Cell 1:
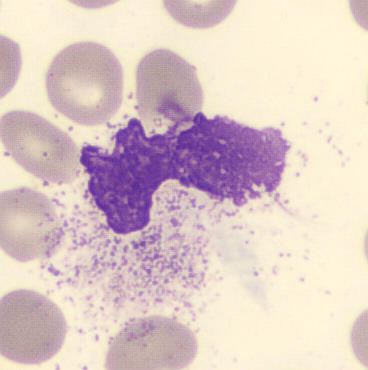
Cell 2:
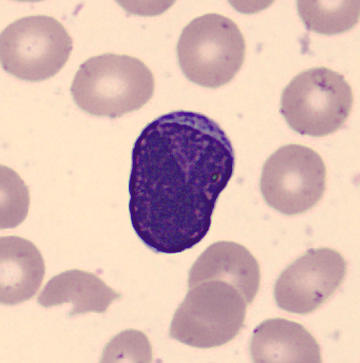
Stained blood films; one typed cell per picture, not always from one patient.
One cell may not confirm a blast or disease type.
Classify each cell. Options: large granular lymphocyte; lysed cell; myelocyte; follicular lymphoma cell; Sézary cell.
Cell 1: lysed cell
Cell 2: Sézary cell